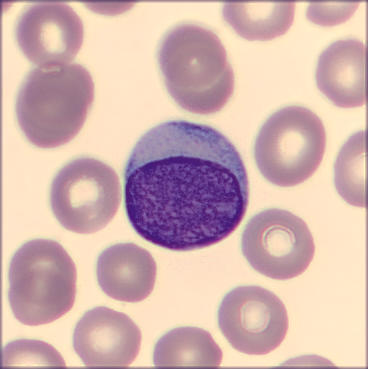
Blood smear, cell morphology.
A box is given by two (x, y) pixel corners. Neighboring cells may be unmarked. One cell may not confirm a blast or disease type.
Lymphocyte: (121, 118)-(250, 252)